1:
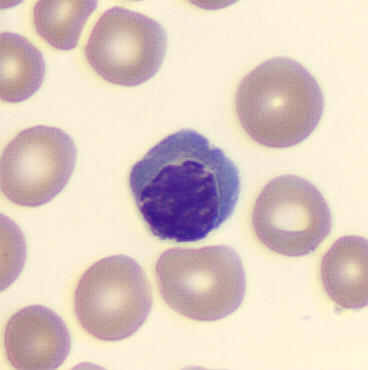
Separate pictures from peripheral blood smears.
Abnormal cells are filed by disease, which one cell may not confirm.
Erythroblast.
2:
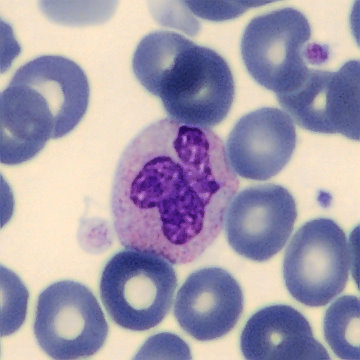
Neutrophil.